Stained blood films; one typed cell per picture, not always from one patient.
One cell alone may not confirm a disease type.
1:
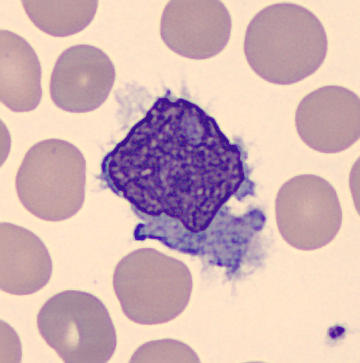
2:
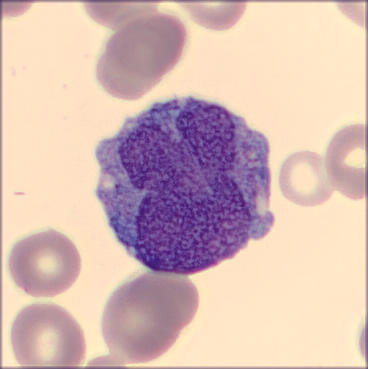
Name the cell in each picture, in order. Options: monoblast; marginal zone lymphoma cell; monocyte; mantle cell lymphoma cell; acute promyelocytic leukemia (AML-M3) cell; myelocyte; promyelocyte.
1: mantle cell lymphoma cell
2: acute promyelocytic leukemia (AML-M3) cell